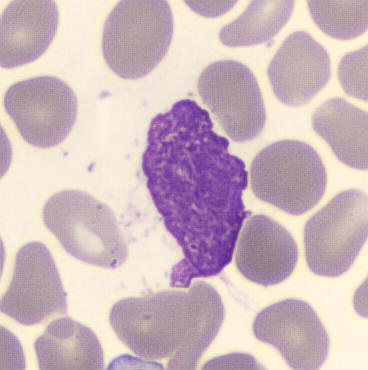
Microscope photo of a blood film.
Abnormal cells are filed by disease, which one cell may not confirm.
Cell type: lysed cell.